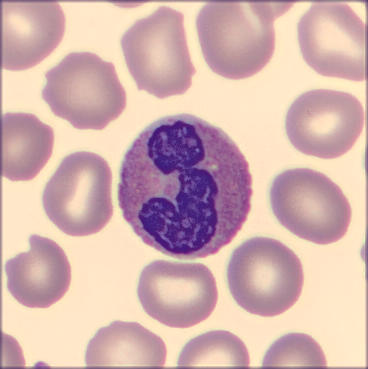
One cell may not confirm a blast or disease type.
Microscope photo of a blood film.
Classified as an eosinophil.